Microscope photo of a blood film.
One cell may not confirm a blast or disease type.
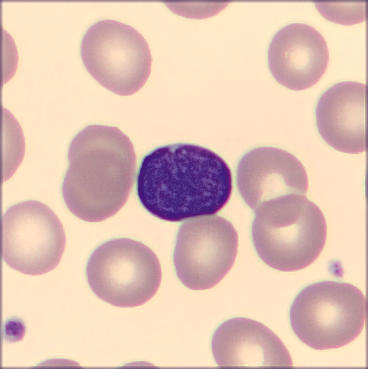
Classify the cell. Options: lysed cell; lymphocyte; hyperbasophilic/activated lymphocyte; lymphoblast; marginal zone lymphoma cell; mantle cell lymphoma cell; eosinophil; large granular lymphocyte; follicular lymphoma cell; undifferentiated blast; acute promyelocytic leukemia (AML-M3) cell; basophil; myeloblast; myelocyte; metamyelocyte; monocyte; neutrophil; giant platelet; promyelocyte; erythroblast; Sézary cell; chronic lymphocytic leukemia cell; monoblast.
The cell is a follicular lymphoma cell.